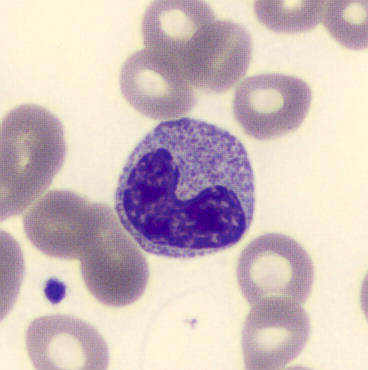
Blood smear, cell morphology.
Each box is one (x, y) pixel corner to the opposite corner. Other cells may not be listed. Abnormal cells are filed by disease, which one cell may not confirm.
(113, 115) to (260, 262): metamyelocyte